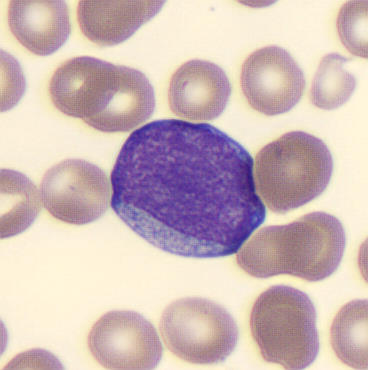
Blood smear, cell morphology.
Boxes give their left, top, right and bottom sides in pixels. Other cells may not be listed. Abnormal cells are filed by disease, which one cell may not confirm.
Myeloblast: left=105, top=117, right=266, bottom=261